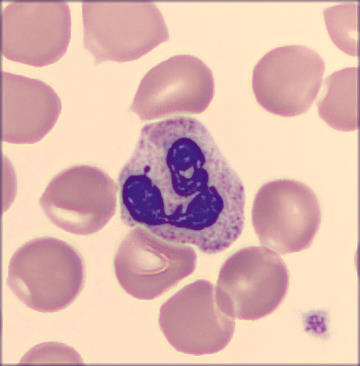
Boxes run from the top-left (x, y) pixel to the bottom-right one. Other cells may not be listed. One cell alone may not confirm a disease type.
Microscope photo of a blood film.
(118, 116) to (246, 254): neutrophil